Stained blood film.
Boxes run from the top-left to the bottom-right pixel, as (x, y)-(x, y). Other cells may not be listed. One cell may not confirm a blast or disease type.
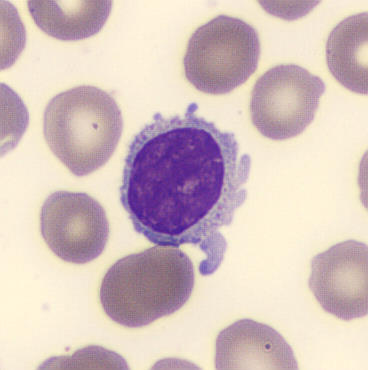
Lymphocyte: (119, 103)-(247, 263)